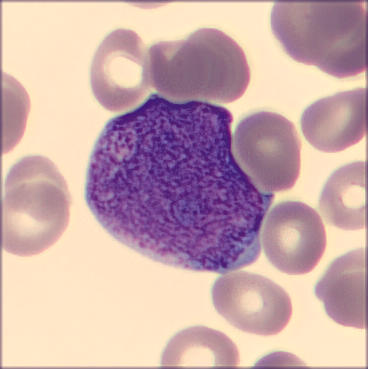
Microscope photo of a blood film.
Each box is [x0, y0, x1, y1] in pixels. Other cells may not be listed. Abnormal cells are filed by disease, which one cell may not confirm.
Acute promyelocytic leukemia (AML-M3) cell: [83, 91, 271, 278]